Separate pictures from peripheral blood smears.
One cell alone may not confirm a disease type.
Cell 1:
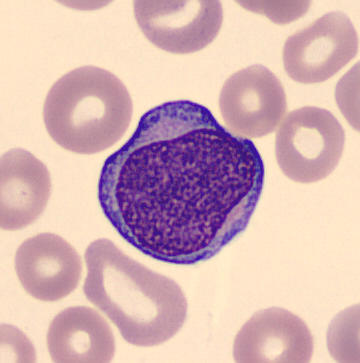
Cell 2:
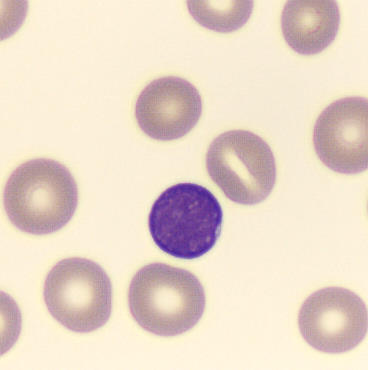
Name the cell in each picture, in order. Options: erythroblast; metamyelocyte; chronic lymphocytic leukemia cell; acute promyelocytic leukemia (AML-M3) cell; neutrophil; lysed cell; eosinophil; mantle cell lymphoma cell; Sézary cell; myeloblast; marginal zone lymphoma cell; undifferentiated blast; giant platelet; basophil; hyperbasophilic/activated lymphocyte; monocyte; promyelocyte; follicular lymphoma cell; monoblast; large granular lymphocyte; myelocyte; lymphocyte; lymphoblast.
Cell 1: hyperbasophilic/activated lymphocyte
Cell 2: follicular lymphoma cell